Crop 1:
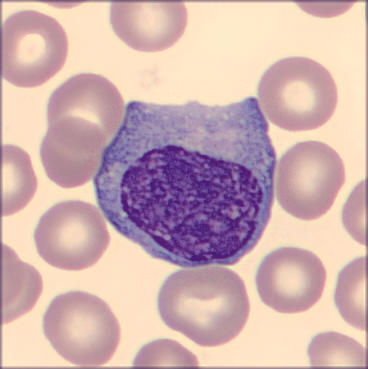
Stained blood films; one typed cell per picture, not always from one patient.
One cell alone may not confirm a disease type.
Hyperbasophilic/activated lymphocyte.
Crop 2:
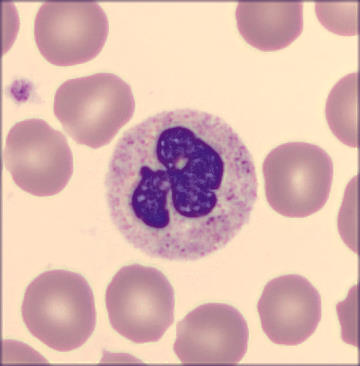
Neutrophil.
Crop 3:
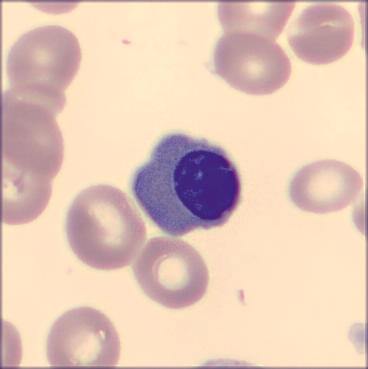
Erythroblast.
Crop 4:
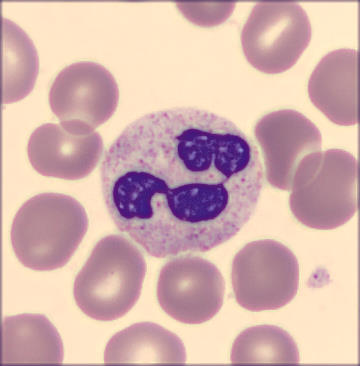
Neutrophil.
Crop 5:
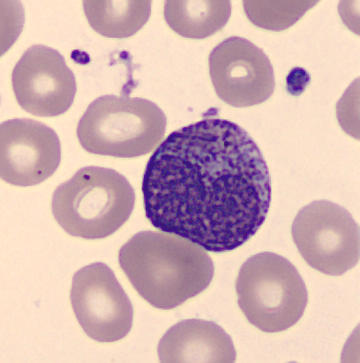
Metamyelocyte.
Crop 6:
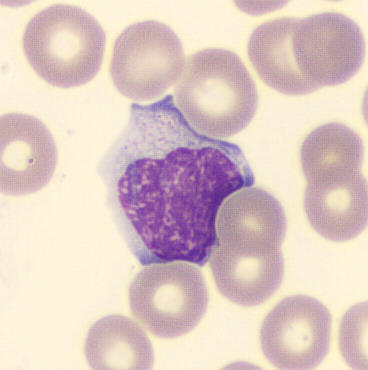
Hyperbasophilic/activated lymphocyte.
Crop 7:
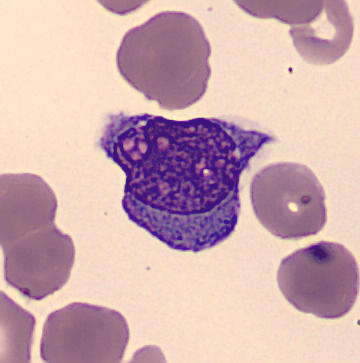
Monoblast.
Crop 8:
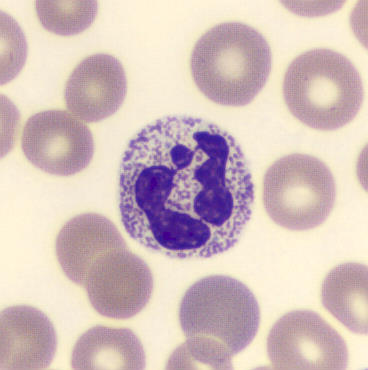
Neutrophil.